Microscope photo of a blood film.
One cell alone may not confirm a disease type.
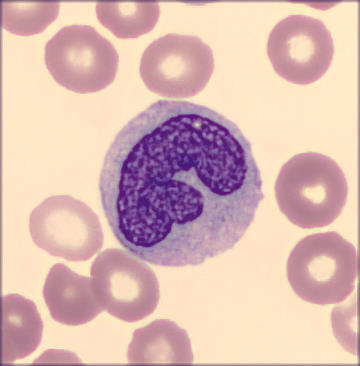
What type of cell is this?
Monocyte.